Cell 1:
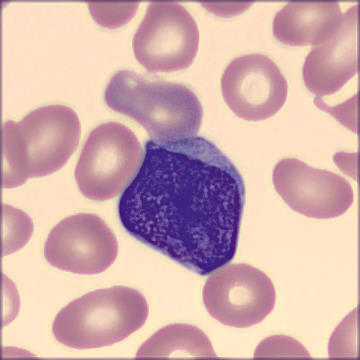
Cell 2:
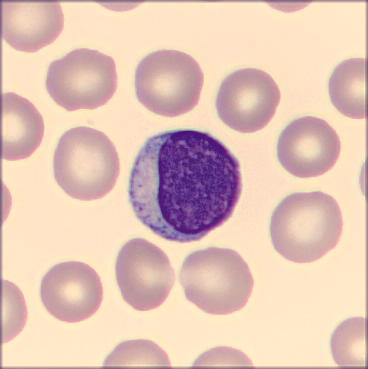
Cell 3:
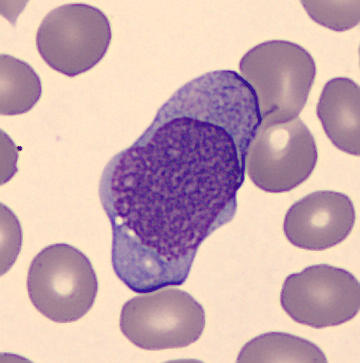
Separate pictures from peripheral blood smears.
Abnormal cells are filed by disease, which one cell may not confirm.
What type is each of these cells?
Cell 1: undifferentiated blast
Cell 2: large granular lymphocyte
Cell 3: myeloblast